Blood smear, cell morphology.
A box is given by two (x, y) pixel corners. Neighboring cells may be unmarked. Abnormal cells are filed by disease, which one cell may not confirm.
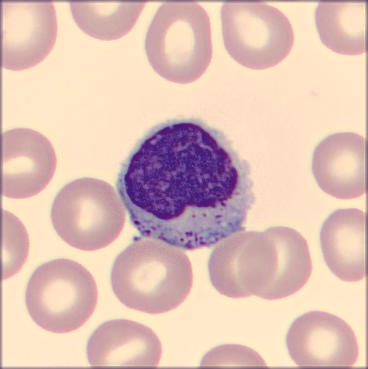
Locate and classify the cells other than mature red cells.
Large granular lymphocyte: (114, 118)-(253, 252)